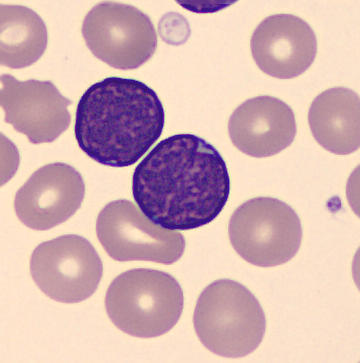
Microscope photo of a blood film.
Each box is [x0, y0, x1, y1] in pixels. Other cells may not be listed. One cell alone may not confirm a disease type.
[73, 75, 164, 167]: lymphoblast
[131, 131, 231, 232]: lymphoblast